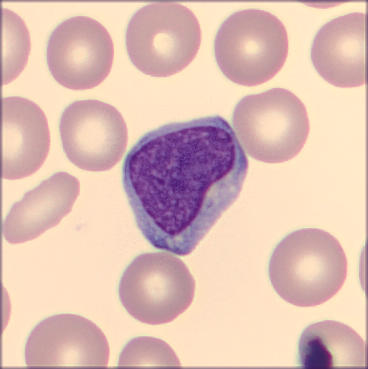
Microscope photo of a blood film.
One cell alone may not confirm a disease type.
The cell is a lymphocyte.